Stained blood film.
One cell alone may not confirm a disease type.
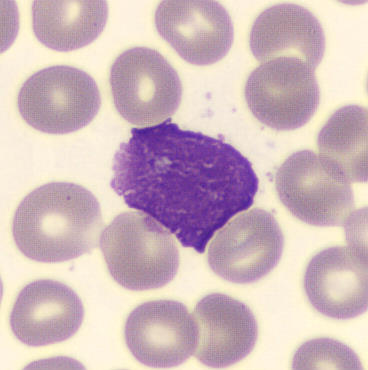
Cell type: lysed cell.